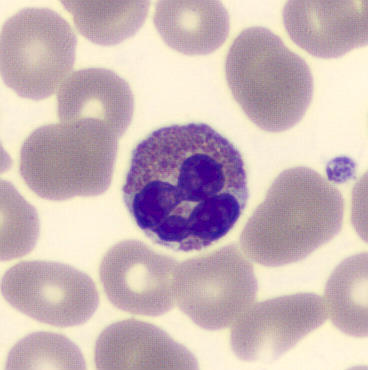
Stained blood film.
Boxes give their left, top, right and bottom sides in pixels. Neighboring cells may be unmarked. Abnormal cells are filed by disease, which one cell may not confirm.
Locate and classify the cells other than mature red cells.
Eosinophil: left=121, top=120, right=251, bottom=254